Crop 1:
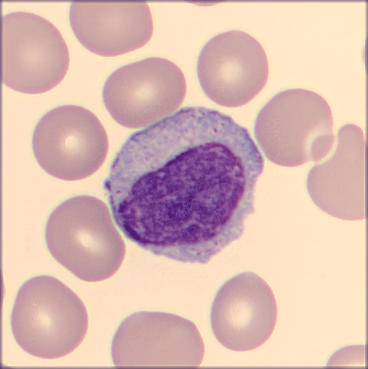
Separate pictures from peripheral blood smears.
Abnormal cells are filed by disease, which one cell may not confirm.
Hyperbasophilic/activated lymphocyte.
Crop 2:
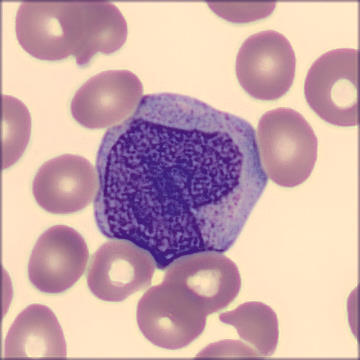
Acute promyelocytic leukemia (AML-M3) cell.
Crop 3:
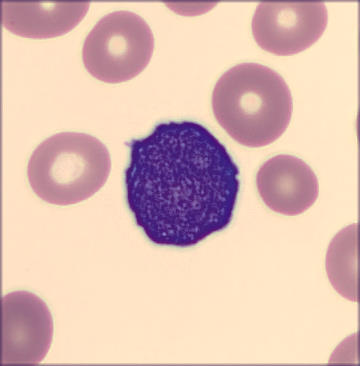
Lymphoblast.
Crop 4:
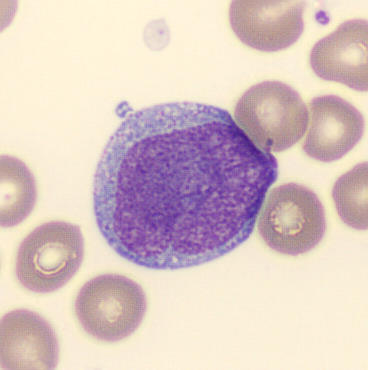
Monoblast.